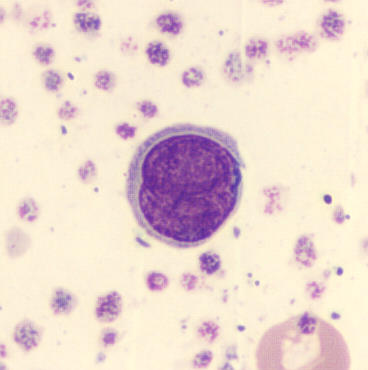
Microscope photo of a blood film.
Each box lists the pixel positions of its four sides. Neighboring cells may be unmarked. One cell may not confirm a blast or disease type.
left=125, top=122, right=247, bottom=249: Sézary cell